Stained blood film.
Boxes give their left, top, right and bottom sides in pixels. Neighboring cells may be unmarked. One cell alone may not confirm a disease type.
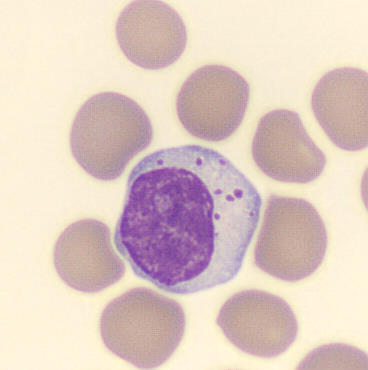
left=112, top=142, right=262, bottom=296: large granular lymphocyte